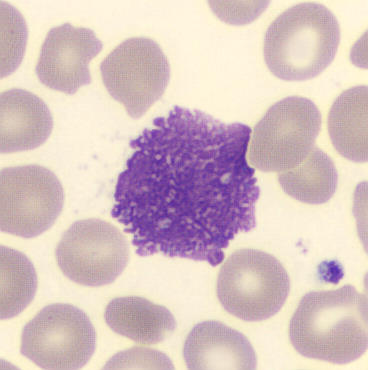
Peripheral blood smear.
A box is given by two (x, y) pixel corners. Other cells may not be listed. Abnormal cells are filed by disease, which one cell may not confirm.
Lysed cell: (110, 105)-(260, 265)